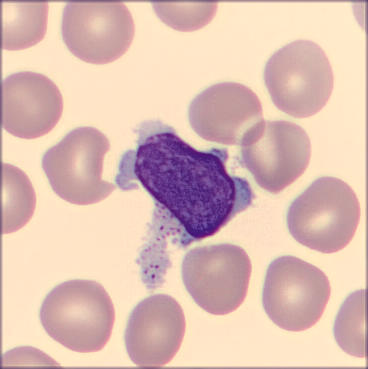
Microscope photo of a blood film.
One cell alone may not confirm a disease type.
Cell type: large granular lymphocyte.